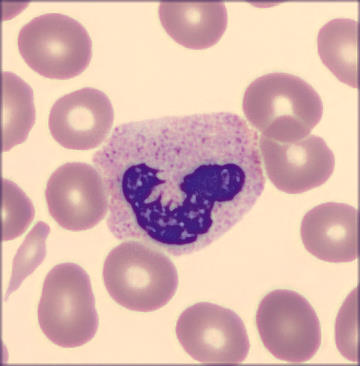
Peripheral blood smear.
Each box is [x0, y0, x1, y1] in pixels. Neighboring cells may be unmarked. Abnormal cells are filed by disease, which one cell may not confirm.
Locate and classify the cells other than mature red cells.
Neutrophil: [91, 111, 263, 259]